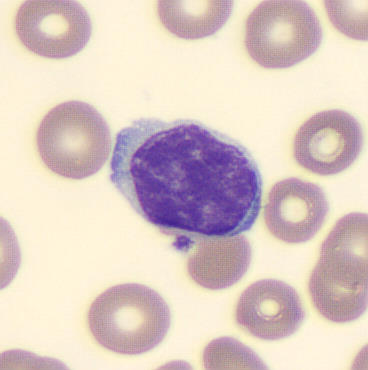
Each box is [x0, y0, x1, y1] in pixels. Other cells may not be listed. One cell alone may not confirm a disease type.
Peripheral blood smear.
Chronic lymphocytic leukemia cell: [107, 112, 266, 242]